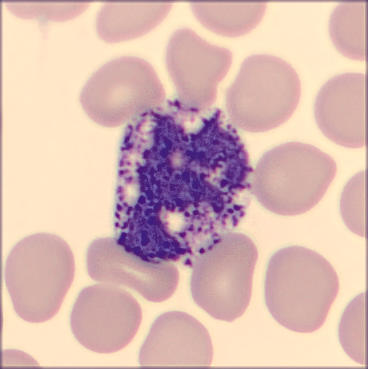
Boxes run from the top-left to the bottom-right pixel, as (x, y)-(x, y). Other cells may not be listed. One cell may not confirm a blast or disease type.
Blood smear, cell morphology.
Basophil: (109, 99)-(252, 265)